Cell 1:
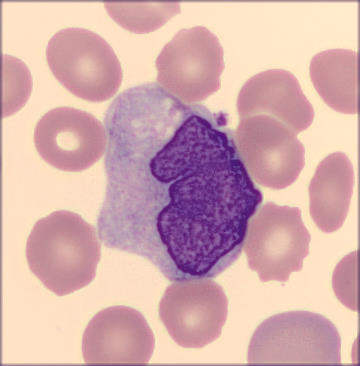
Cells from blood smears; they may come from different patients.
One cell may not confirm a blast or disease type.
Monocyte.
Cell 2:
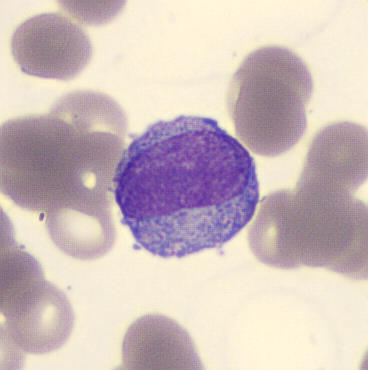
Monoblast.
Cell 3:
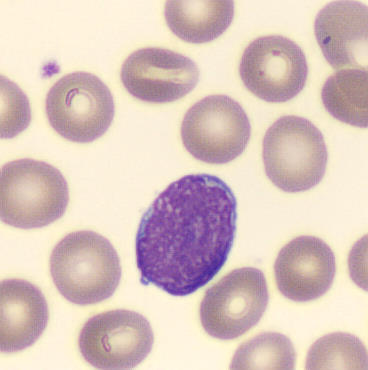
Lymphoblast.
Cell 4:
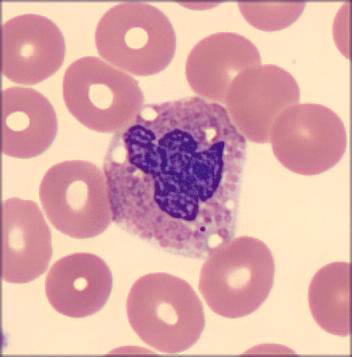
Eosinophil.